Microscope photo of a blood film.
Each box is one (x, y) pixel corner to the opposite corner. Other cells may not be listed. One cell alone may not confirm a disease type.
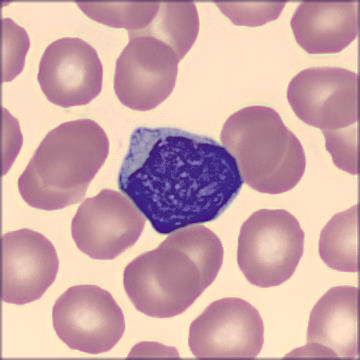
(119, 122) to (241, 235): chronic lymphocytic leukemia cell